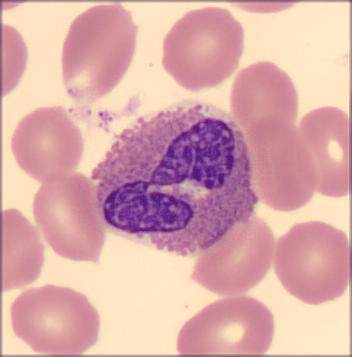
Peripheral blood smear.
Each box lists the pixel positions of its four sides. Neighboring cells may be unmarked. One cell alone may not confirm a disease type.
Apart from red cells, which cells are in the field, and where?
Eosinophil: left=91, top=100, right=256, bottom=259